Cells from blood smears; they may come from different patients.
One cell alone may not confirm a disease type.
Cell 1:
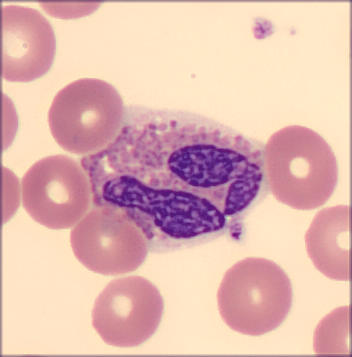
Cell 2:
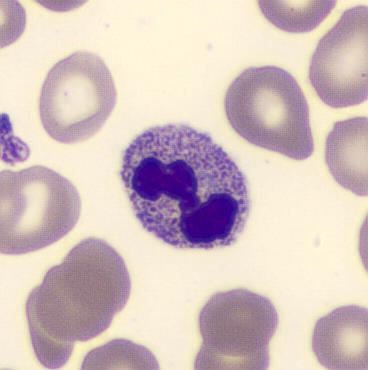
Cell 1: eosinophil
Cell 2: neutrophil